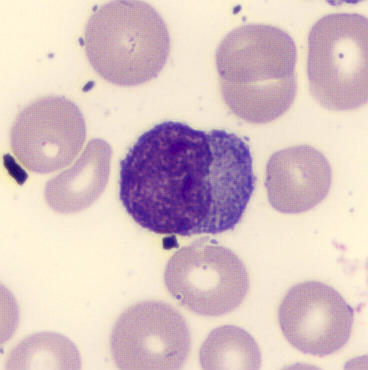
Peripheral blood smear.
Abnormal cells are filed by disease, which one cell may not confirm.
Cell type: lymphoblast.